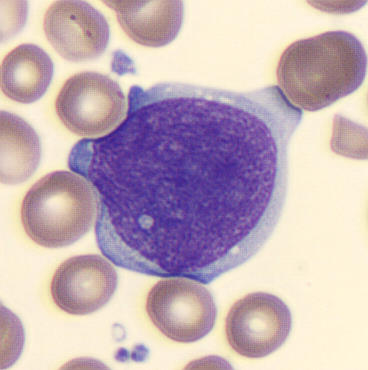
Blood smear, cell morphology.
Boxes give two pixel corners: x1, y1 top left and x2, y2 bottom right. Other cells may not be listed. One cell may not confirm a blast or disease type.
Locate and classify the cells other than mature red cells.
Monoblast: x1=70 y1=79 x2=289 y2=284